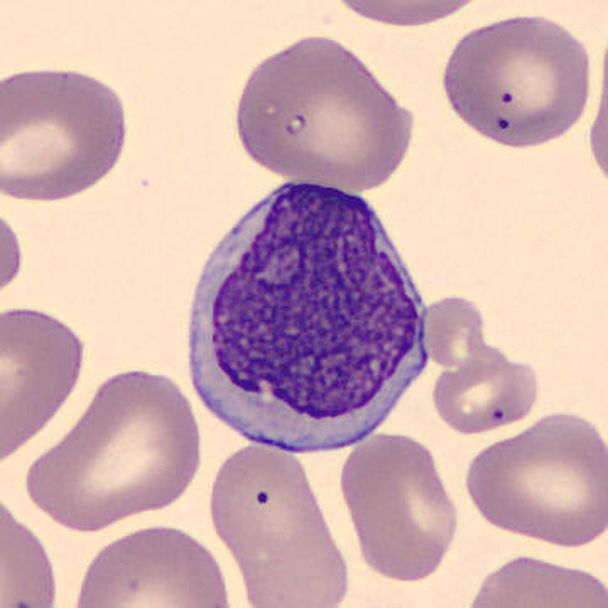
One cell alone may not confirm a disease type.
Stained blood film.
Cell type: myeloblast.